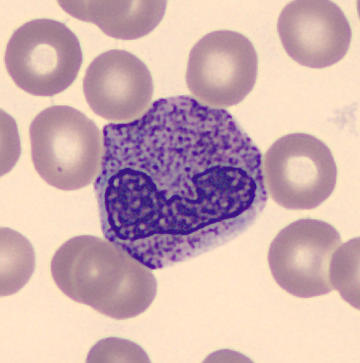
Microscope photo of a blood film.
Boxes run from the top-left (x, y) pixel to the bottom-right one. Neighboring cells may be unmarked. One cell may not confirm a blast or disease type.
(91, 93) to (270, 272): metamyelocyte